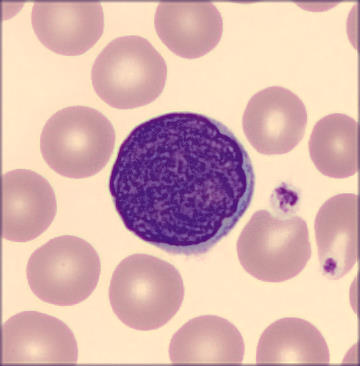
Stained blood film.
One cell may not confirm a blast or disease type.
Classified as a Sézary cell.